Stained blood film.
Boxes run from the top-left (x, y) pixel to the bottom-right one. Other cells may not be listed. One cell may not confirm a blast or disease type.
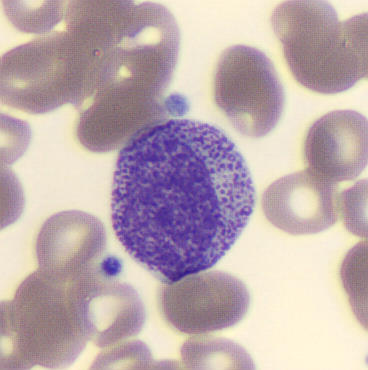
Promyelocyte: (105, 114) to (258, 284)